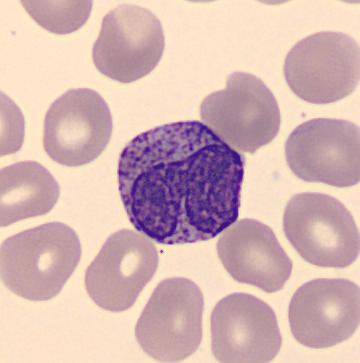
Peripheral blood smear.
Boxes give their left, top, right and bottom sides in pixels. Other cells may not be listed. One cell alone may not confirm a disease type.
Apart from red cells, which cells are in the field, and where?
Metamyelocyte: left=114, top=118, right=247, bottom=247